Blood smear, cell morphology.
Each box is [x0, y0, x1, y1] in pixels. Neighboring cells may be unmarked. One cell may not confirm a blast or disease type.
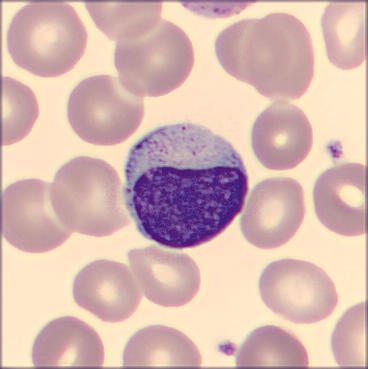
[122, 121, 250, 250]: large granular lymphocyte
[170, 2, 269, 19]: large granular lymphocyte